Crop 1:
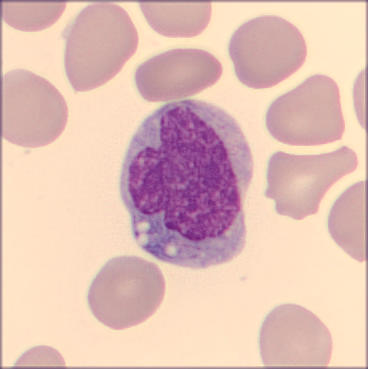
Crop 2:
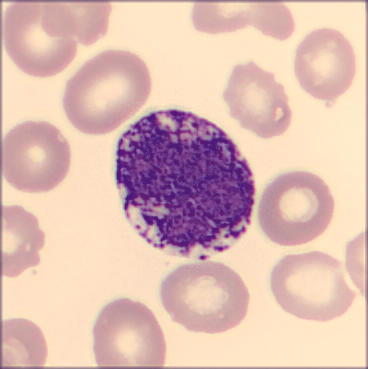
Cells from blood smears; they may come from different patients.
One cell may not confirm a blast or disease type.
Crop 1: monocyte
Crop 2: basophil